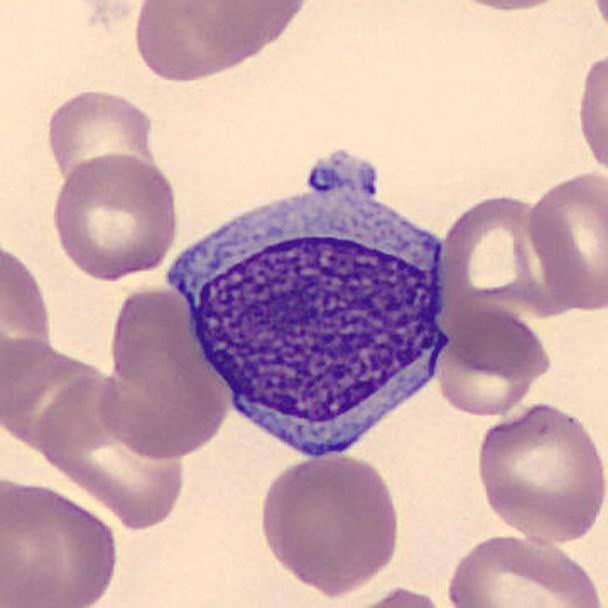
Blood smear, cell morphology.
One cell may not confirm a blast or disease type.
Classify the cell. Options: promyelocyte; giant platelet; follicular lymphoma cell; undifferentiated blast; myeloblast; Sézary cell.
This is a myeloblast.